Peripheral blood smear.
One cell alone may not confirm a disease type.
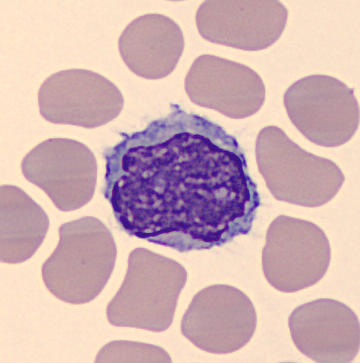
This is a mantle cell lymphoma cell.